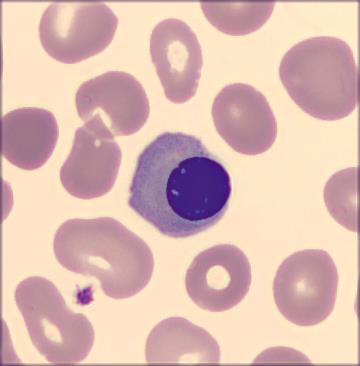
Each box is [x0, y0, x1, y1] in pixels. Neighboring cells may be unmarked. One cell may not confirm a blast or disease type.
Stained blood film.
Erythroblast: [127, 131, 231, 238]